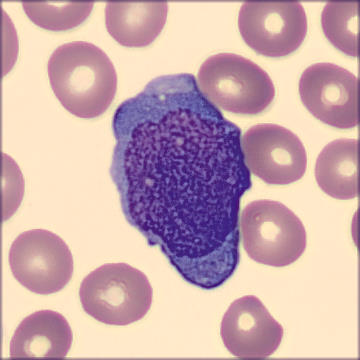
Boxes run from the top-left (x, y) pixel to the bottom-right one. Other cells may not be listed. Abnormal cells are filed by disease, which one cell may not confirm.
Stained blood film.
Acute promyelocytic leukemia (AML-M3) cell: (108, 71) to (253, 291)